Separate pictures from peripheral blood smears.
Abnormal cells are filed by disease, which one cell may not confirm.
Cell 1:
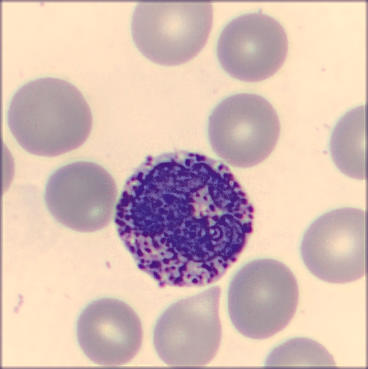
Basophil.
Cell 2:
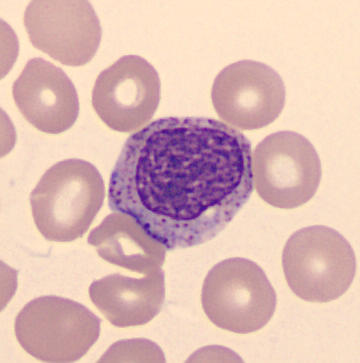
Myelocyte.
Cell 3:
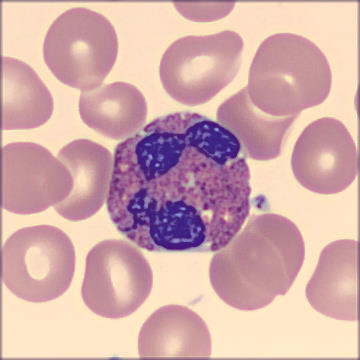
Eosinophil.
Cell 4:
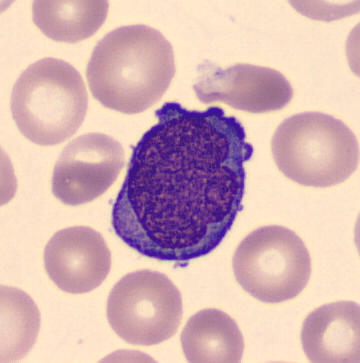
Lymphocyte.